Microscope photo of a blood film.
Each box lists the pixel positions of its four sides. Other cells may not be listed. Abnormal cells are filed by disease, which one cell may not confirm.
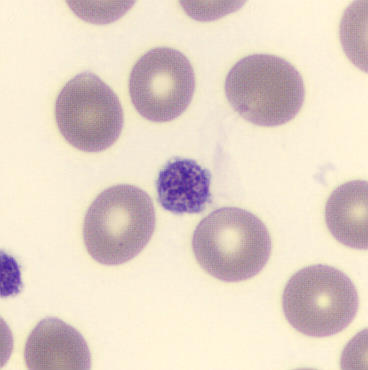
Giant platelet: left=131, top=142, right=233, bottom=217